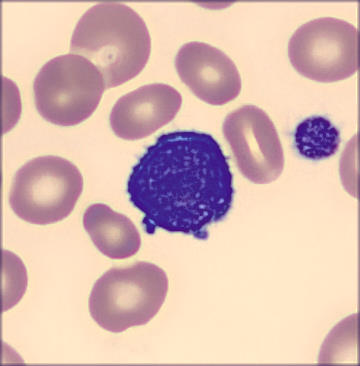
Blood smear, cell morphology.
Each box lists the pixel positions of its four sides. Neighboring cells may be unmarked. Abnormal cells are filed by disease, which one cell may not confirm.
Lymphocyte: left=124, top=127, right=235, bottom=238